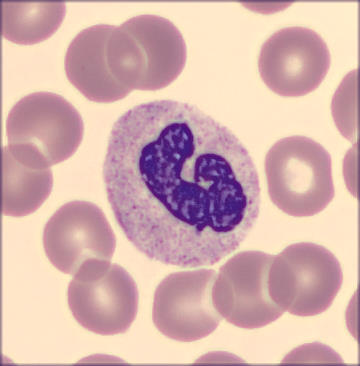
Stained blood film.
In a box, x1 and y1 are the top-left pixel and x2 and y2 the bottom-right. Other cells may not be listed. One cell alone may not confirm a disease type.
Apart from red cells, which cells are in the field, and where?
Neutrophil: x1=100 y1=99 x2=261 y2=269